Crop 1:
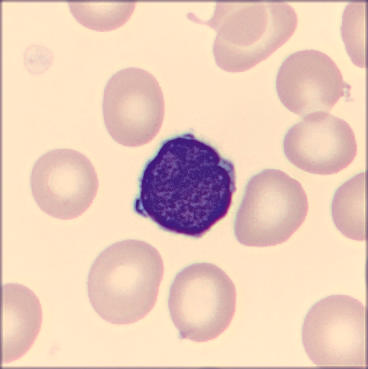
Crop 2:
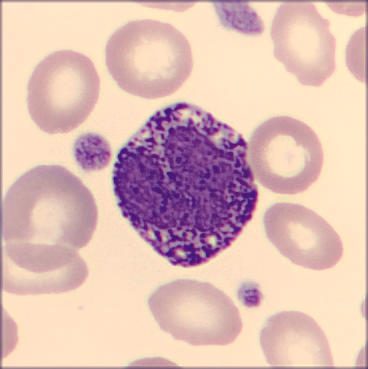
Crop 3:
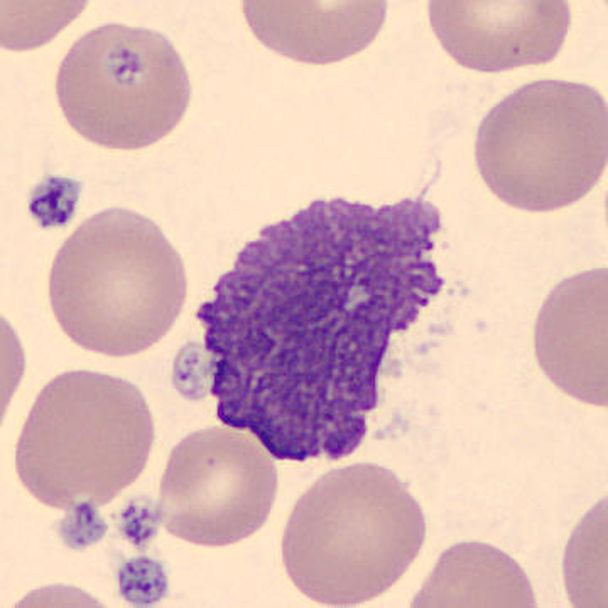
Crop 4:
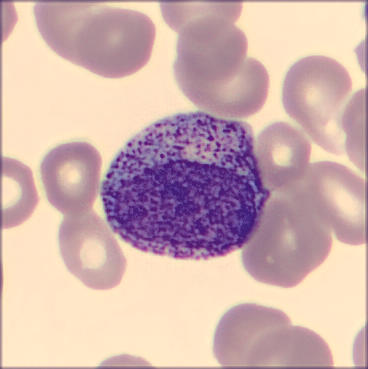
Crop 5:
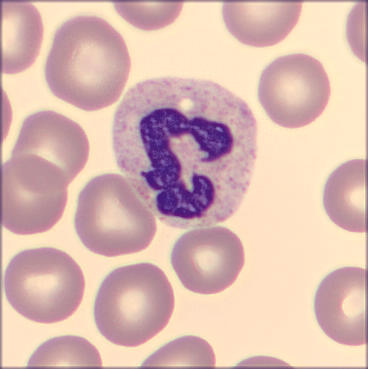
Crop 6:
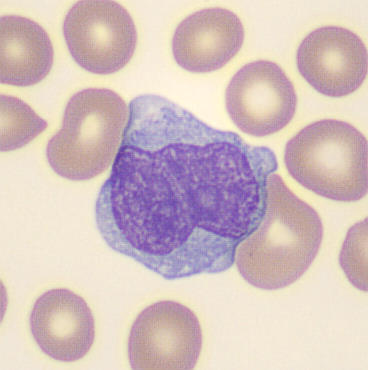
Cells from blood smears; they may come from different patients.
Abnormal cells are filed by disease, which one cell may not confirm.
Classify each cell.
Crop 1: Sézary cell
Crop 2: basophil
Crop 3: lysed cell
Crop 4: promyelocyte
Crop 5: neutrophil
Crop 6: monocyte